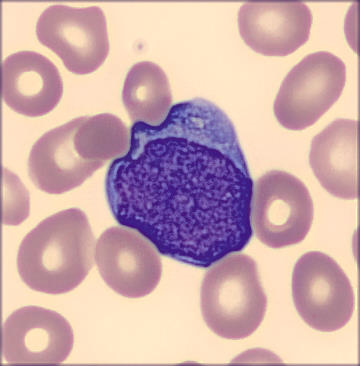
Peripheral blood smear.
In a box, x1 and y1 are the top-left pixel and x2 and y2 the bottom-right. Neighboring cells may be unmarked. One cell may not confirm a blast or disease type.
Undifferentiated blast: x1=103 y1=101 x2=255 y2=268